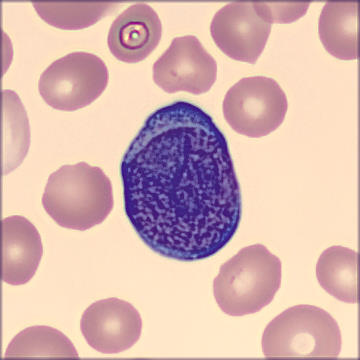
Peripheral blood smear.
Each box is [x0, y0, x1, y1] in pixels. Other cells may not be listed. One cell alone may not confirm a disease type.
[119, 100, 246, 262]: lymphoblast